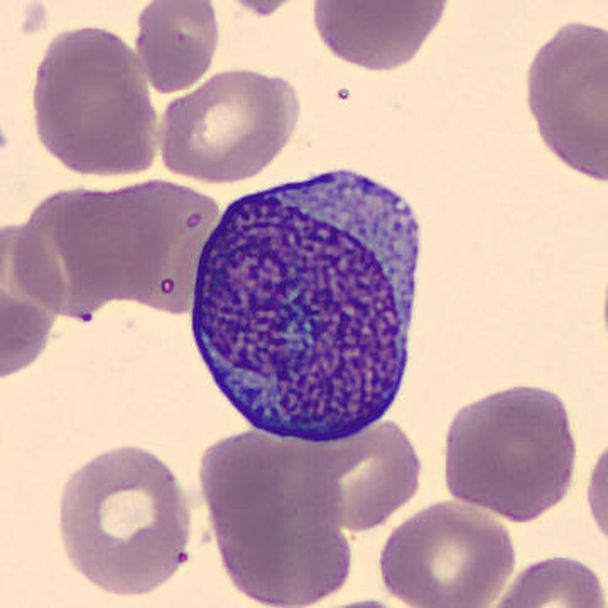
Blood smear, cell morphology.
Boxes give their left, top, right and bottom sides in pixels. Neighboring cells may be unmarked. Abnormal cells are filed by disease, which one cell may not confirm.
Myeloblast: left=189, top=169, right=424, bottom=443